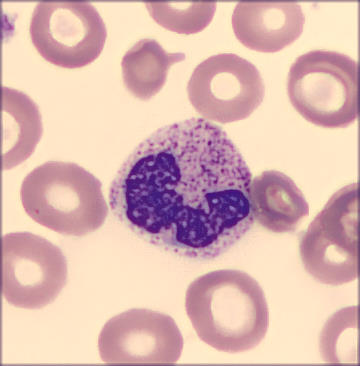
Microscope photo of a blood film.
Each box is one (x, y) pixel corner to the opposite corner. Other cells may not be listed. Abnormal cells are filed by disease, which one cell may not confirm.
Neutrophil: (108, 117) to (256, 262)